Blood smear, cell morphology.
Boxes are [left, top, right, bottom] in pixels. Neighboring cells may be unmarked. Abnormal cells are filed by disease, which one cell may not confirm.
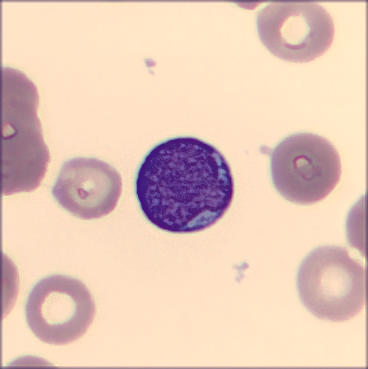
[133, 134, 235, 237]: undifferentiated blast